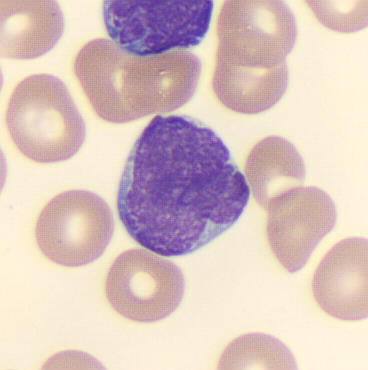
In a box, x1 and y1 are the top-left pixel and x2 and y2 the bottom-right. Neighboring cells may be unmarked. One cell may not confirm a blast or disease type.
Peripheral blood smear.
Lymphoblast: x1=111 y1=111 x2=250 y2=259